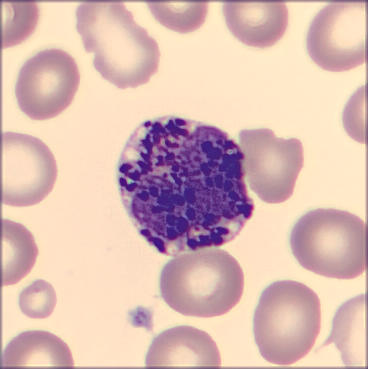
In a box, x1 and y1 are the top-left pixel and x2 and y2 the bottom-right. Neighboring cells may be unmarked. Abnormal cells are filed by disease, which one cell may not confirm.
Stained blood film.
x1=113 y1=113 x2=252 y2=257: basophil